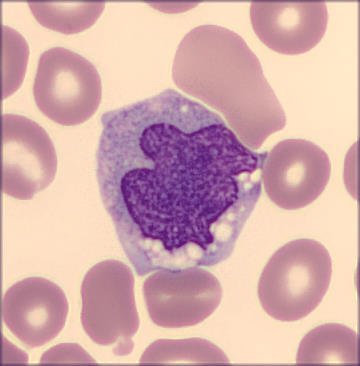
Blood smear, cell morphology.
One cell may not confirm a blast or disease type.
Monocyte.